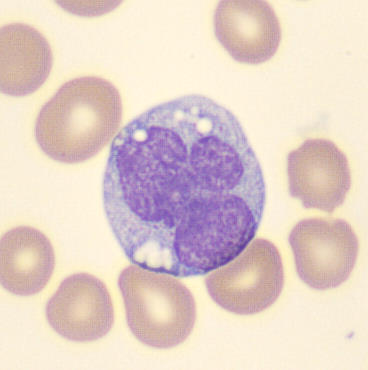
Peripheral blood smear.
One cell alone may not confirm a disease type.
Cell type: monocyte.